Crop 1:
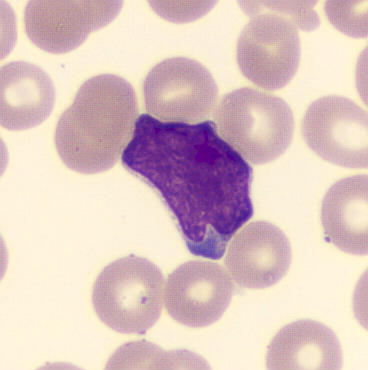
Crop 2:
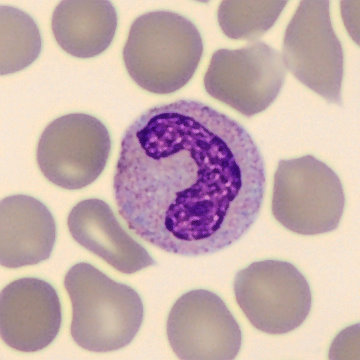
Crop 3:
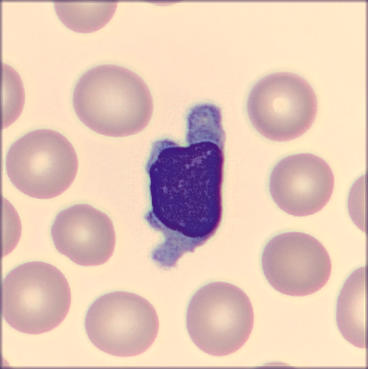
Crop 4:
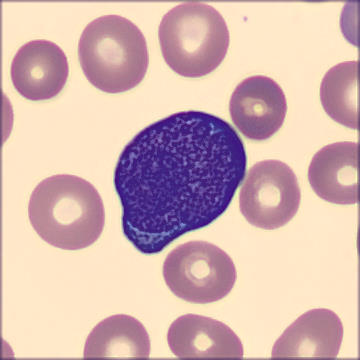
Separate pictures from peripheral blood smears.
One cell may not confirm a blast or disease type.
Crop 1: follicular lymphoma cell
Crop 2: neutrophil
Crop 3: chronic lymphocytic leukemia cell
Crop 4: acute promyelocytic leukemia (AML-M3) cell